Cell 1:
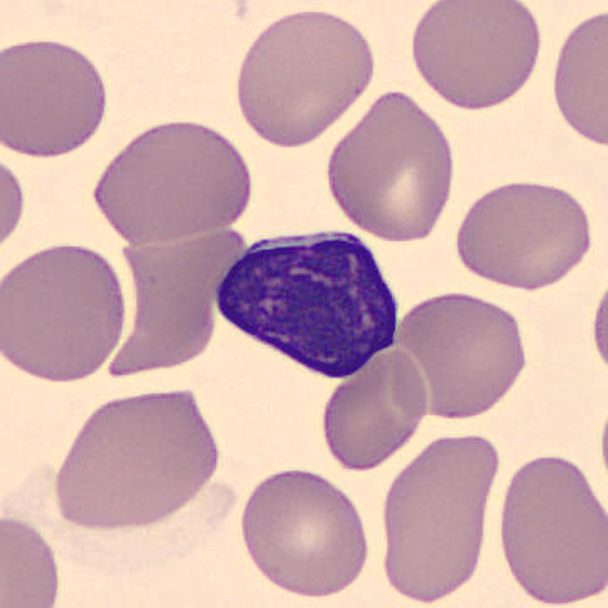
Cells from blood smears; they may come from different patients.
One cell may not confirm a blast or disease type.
Chronic lymphocytic leukemia cell.
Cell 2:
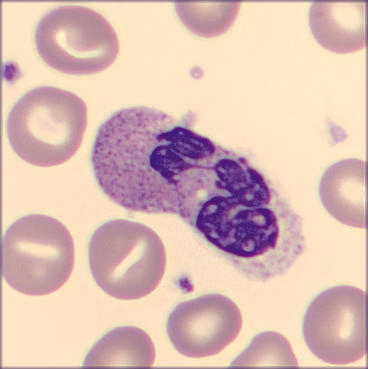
Neutrophil.
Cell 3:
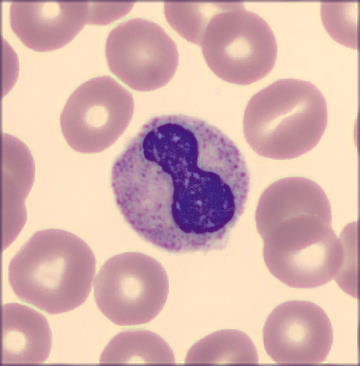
Metamyelocyte.